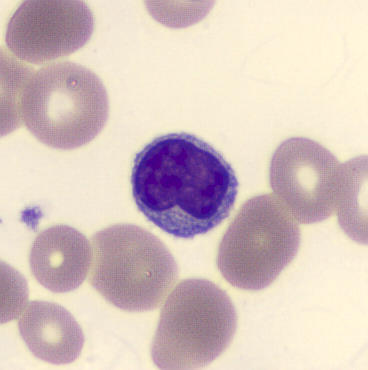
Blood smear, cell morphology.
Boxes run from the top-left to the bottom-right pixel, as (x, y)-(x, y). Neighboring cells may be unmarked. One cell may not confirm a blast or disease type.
Lymphocyte: (129, 129)-(240, 239)